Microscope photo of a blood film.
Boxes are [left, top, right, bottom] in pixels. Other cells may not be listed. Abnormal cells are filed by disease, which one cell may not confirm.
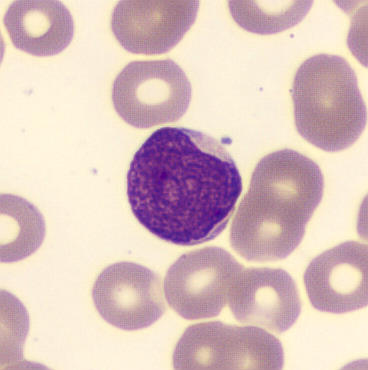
[123, 125, 243, 248]: myeloblast